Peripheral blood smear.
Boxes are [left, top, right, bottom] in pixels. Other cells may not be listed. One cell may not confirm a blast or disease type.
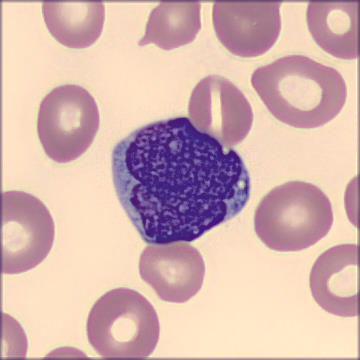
Lymphoblast: [109, 115, 251, 248]